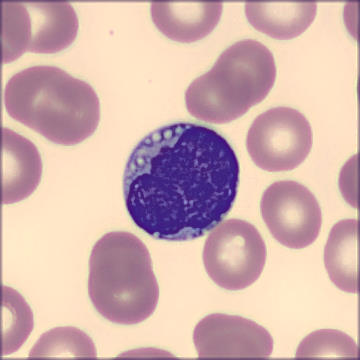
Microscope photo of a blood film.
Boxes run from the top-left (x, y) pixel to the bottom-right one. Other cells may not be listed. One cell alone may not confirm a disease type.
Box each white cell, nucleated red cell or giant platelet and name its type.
Undifferentiated blast: (121, 120) to (242, 243)